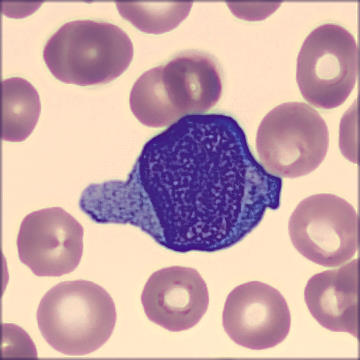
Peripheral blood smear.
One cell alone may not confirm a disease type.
Lymphoblast.